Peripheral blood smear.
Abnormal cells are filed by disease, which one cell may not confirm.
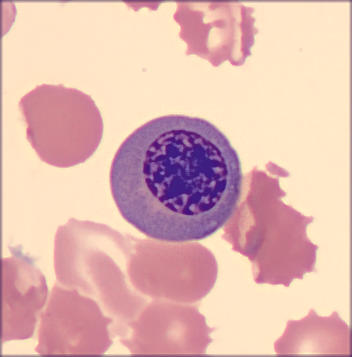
This is an erythroblast.